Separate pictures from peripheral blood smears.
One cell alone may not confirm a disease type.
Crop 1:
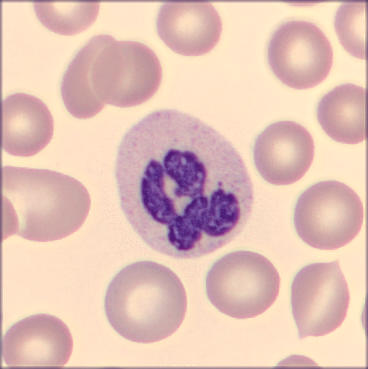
Neutrophil.
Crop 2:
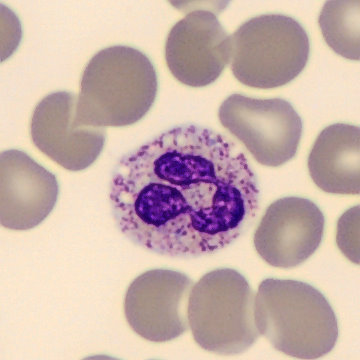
Neutrophil.